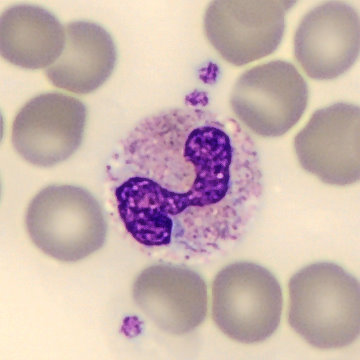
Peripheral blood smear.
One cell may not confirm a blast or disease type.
This is a neutrophil.